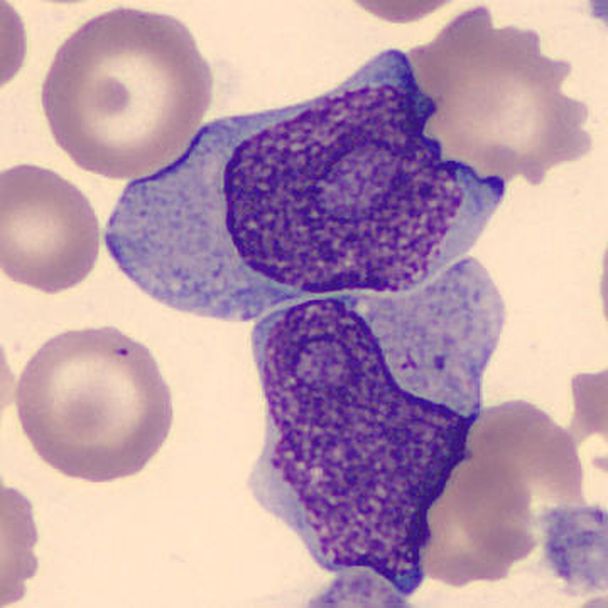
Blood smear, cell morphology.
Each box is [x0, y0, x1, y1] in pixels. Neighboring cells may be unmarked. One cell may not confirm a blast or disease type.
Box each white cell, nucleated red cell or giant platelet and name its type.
Myeloblast: [100, 49, 524, 317]
Myeloblast: [220, 257, 524, 577]